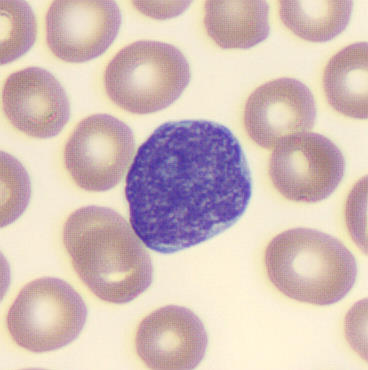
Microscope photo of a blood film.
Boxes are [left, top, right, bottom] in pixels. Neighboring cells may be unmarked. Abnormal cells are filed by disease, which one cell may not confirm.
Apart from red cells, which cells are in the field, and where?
Undifferentiated blast: [123, 114, 256, 257]